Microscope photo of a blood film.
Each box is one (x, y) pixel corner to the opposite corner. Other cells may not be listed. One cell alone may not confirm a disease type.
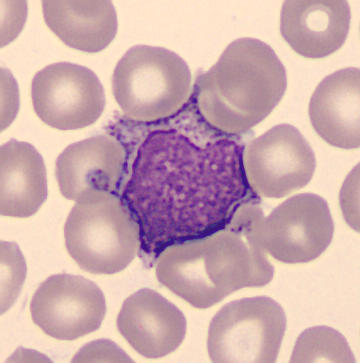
Myelocyte: (102, 88) to (248, 258)